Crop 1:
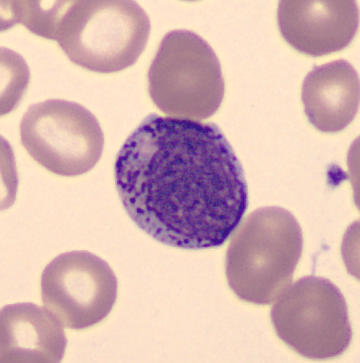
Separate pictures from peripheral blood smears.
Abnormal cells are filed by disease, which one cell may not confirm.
Myelocyte.
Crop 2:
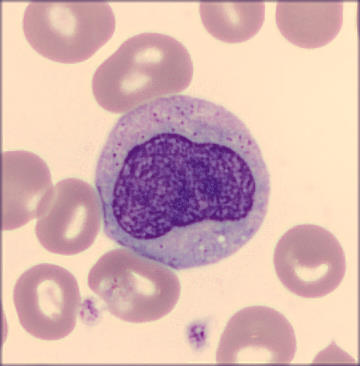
Monocyte.
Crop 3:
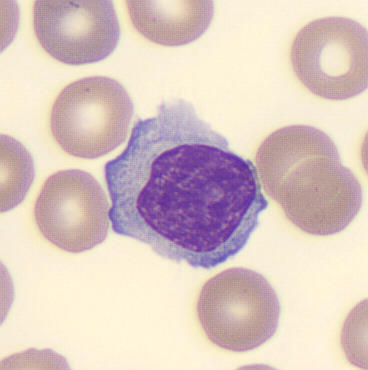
Marginal zone lymphoma cell.
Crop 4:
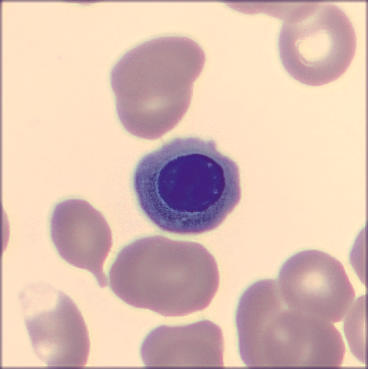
Erythroblast.